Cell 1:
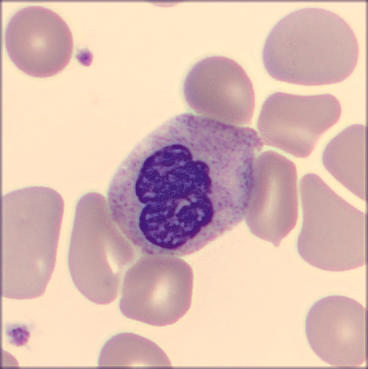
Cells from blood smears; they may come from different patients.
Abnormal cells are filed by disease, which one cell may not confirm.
Neutrophil.
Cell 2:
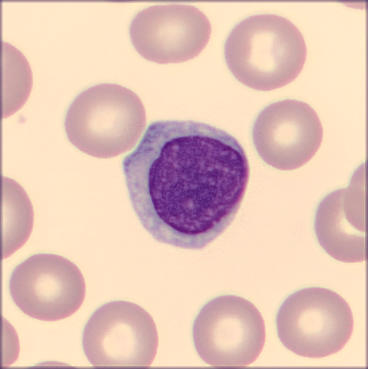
Lymphocyte.
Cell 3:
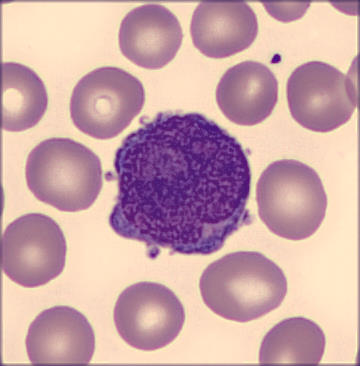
Acute promyelocytic leukemia (AML-M3) cell.